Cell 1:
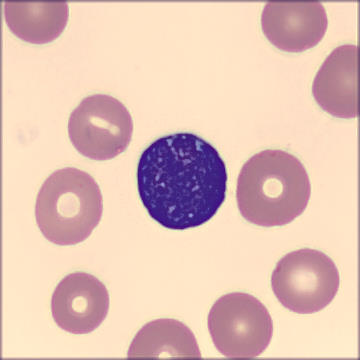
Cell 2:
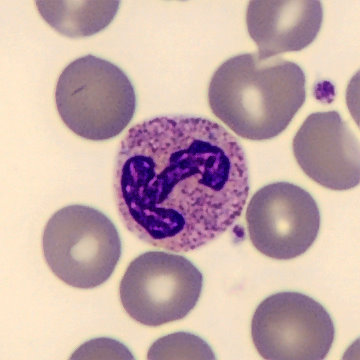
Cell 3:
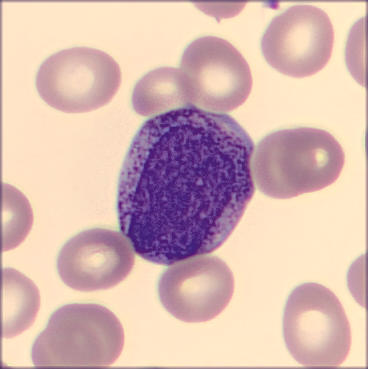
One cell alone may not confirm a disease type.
Stained blood films; one typed cell per picture, not always from one patient.
Cell 1: lymphoblast
Cell 2: neutrophil
Cell 3: myelocyte